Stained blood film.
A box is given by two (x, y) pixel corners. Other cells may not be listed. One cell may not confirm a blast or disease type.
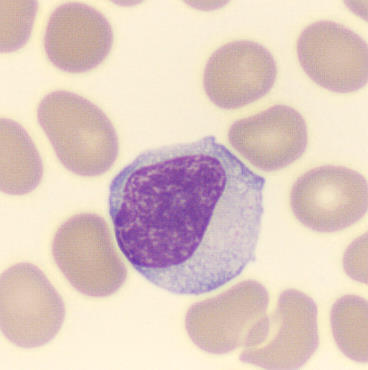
Large granular lymphocyte: (105, 134)-(268, 297)